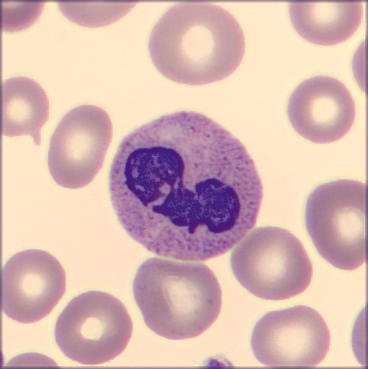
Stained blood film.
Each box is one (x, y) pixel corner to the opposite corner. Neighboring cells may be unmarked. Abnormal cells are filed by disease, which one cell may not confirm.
(107, 110) to (263, 263): neutrophil